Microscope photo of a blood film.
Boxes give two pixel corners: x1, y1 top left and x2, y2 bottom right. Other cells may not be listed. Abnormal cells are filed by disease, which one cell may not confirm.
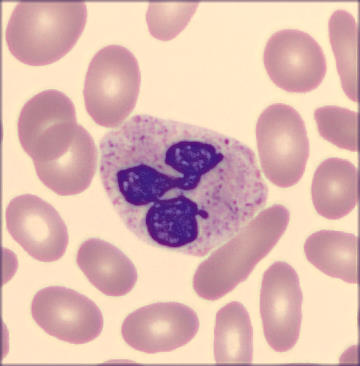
Neutrophil: x1=96 y1=113 x2=265 y2=257